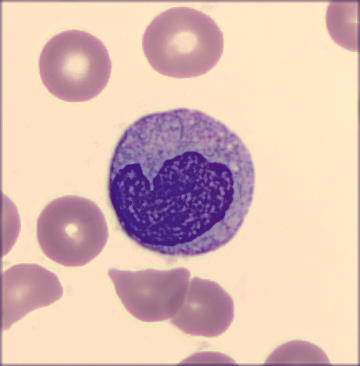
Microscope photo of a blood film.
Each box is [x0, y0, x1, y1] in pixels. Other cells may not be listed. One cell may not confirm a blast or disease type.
Monocyte: [105, 104, 256, 258]